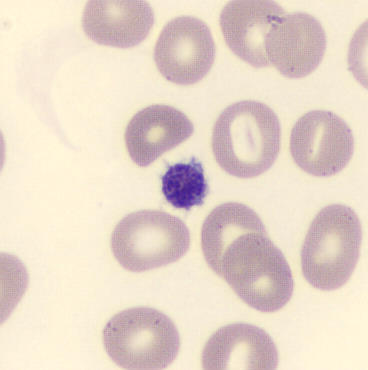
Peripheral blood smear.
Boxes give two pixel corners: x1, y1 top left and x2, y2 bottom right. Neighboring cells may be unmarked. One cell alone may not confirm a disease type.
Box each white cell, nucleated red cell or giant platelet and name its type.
Giant platelet: x1=138 y1=152 x2=208 y2=219